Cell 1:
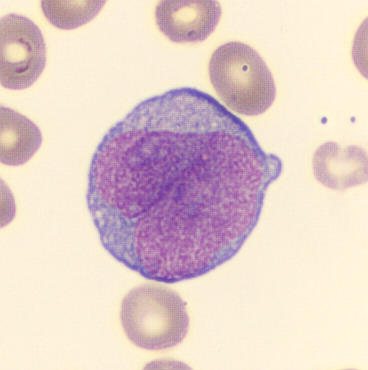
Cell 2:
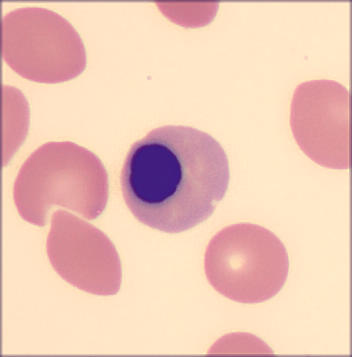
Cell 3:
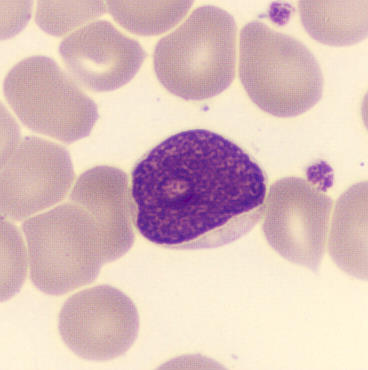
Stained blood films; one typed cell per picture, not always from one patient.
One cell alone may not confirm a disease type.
Cell 1: acute promyelocytic leukemia (AML-M3) cell
Cell 2: erythroblast
Cell 3: myeloblast